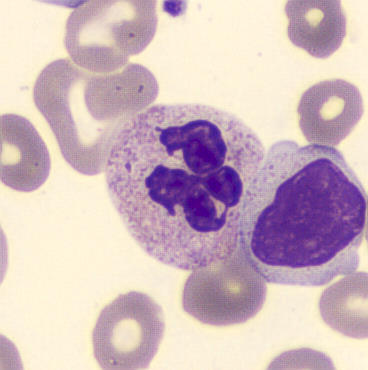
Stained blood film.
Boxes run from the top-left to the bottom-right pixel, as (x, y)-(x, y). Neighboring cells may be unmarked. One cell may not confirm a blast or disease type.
(102, 100)-(265, 272): neutrophil
(239, 138)-(365, 288): lymphocyte